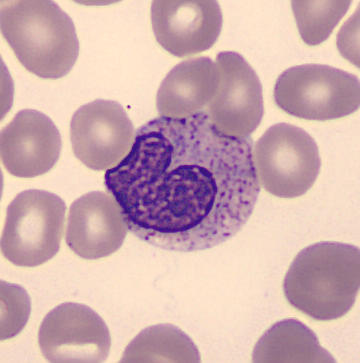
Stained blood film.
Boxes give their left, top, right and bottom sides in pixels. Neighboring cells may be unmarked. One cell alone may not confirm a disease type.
Metamyelocyte: left=102, top=110, right=261, bottom=255